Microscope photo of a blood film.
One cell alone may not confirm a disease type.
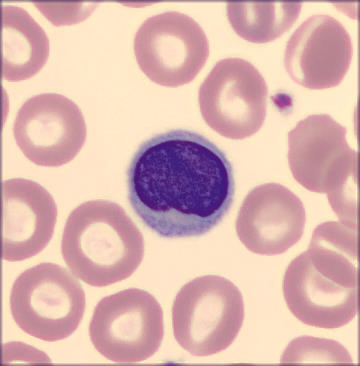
Lymphocyte.